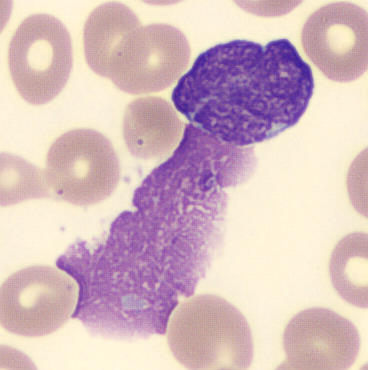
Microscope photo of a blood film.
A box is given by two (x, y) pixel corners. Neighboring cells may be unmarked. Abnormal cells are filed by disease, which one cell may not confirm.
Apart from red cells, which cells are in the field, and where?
Lysed cell: (40, 154)-(202, 335)
Mantle cell lymphoma cell: (172, 36)-(315, 146)